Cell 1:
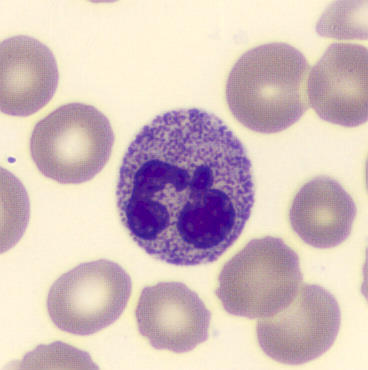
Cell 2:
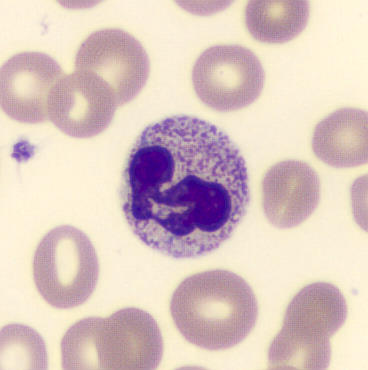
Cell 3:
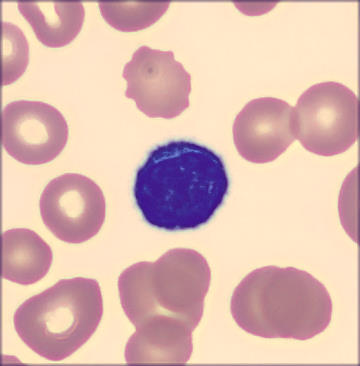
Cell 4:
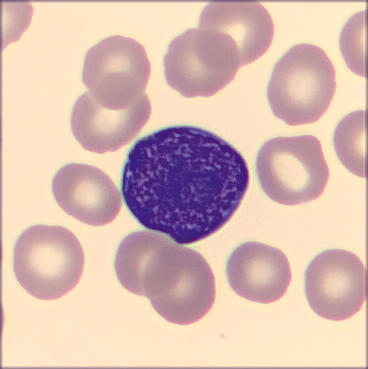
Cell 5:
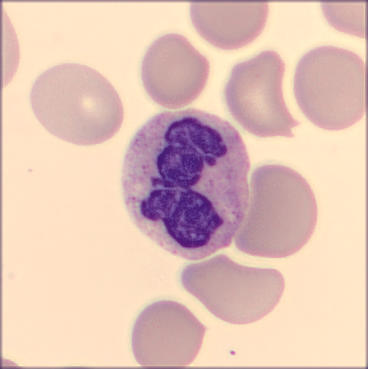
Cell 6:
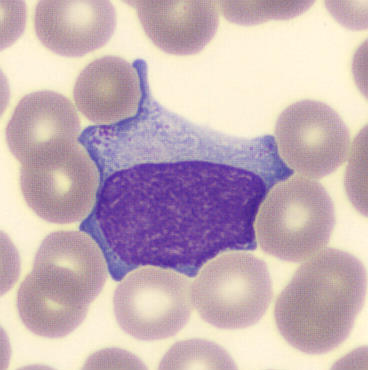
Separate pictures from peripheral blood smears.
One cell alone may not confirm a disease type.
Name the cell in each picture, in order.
Cell 1: neutrophil
Cell 2: neutrophil
Cell 3: lymphocyte
Cell 4: lymphoblast
Cell 5: neutrophil
Cell 6: hyperbasophilic/activated lymphocyte